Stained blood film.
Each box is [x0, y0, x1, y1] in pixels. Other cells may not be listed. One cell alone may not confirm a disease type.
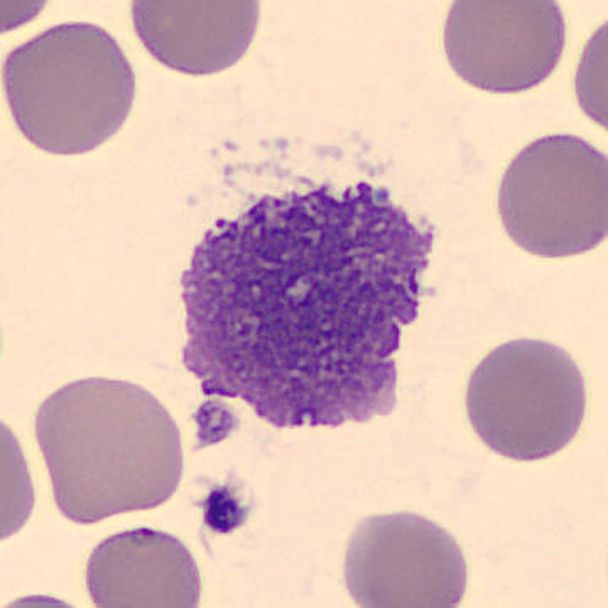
Lysed cell: [177, 172, 435, 428]